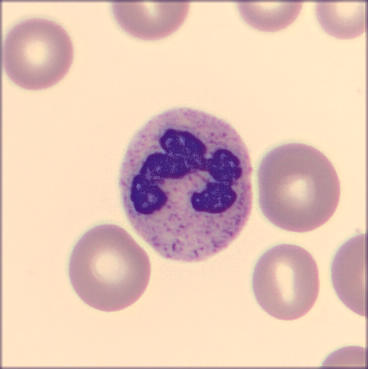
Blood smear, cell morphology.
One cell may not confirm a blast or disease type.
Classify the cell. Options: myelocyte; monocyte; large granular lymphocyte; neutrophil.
The cell is a neutrophil.